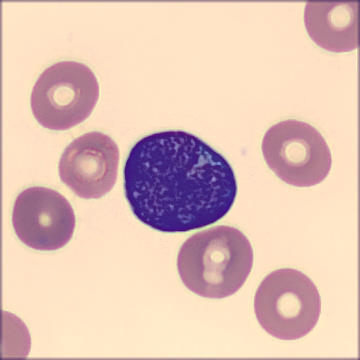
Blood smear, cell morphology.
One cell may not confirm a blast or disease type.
Lymphoblast.